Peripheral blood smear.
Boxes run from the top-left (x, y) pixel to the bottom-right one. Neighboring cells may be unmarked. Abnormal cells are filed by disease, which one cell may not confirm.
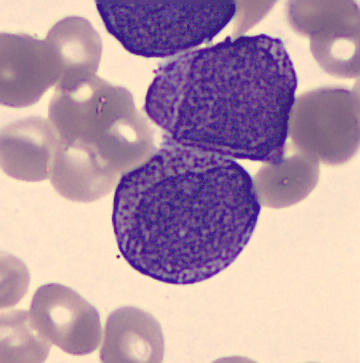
Acute promyelocytic leukemia (AML-M3) cell: (109, 144) to (261, 289)
Acute promyelocytic leukemia (AML-M3) cell: (144, 32) to (298, 165)